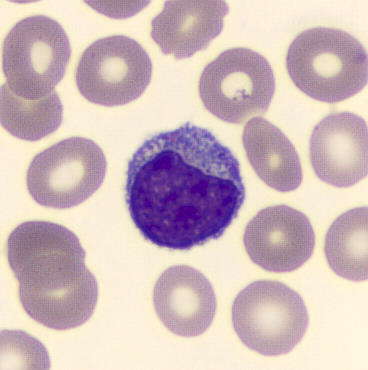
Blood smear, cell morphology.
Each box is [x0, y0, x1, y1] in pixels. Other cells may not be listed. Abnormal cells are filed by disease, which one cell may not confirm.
[121, 121, 248, 252]: lymphocyte